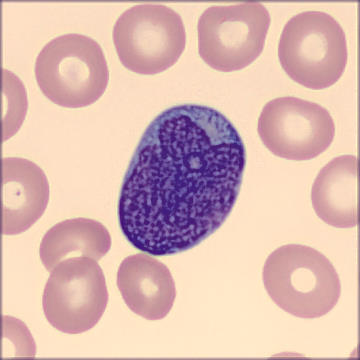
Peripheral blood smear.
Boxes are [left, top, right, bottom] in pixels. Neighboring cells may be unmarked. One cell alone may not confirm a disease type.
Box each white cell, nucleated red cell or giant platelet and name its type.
Undifferentiated blast: [116, 101, 249, 256]